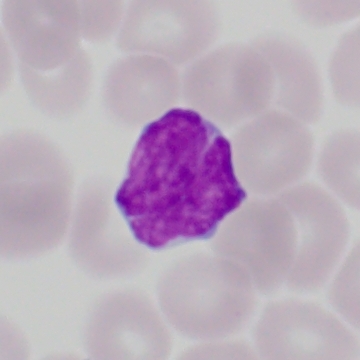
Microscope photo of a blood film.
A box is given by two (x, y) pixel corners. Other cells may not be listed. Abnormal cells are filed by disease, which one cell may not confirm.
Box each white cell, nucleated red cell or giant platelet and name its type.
Follicular lymphoma cell: (111, 103)-(244, 252)